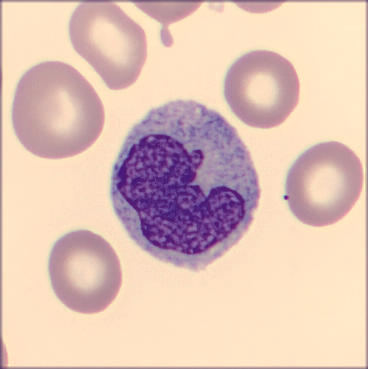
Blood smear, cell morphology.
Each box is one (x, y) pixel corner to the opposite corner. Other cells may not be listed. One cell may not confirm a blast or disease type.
Monocyte: (105, 99) to (260, 271)